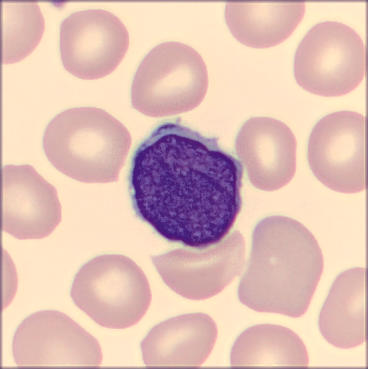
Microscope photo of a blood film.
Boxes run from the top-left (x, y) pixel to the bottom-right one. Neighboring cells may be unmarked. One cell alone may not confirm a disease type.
Sézary cell: (127, 119) to (242, 248)